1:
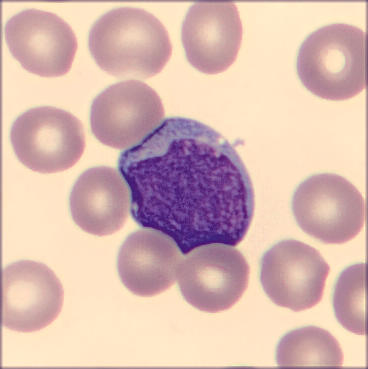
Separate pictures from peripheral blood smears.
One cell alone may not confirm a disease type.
Undifferentiated blast.
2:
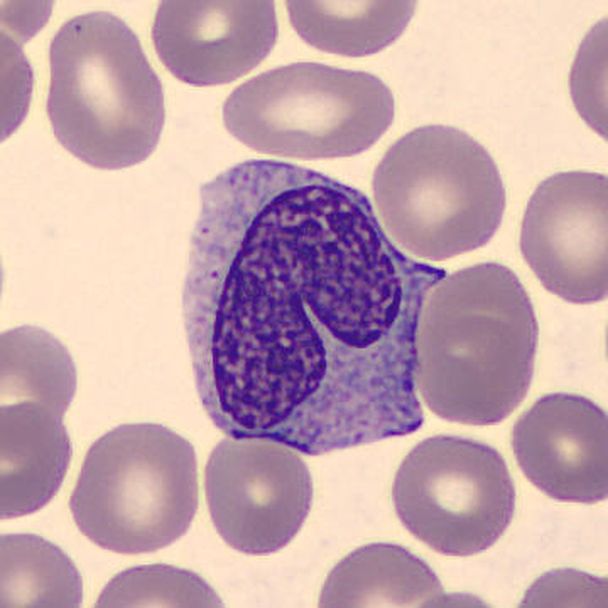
Monocyte.
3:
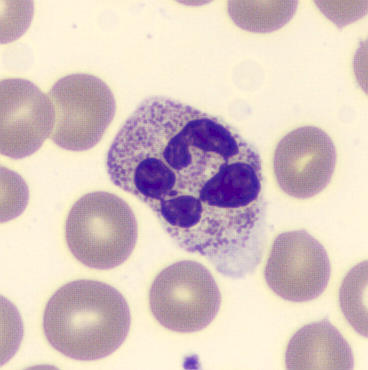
Neutrophil.